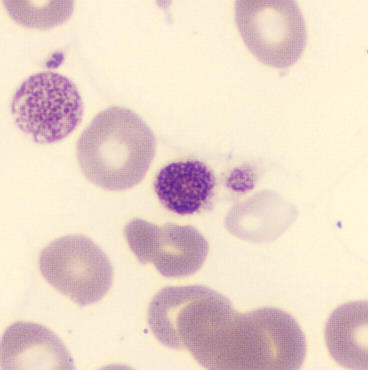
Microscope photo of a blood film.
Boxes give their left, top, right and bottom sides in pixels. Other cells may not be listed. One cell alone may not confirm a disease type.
left=9, top=71, right=85, bottom=145: giant platelet
left=151, top=161, right=220, bottom=214: giant platelet